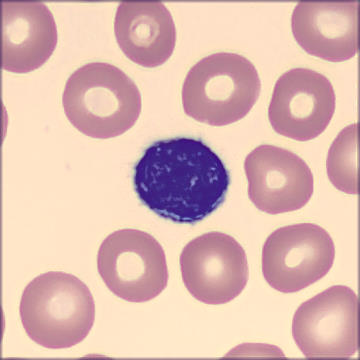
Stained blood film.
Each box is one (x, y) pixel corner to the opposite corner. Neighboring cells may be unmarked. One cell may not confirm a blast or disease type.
Chronic lymphocytic leukemia cell: (131, 134) to (230, 225)